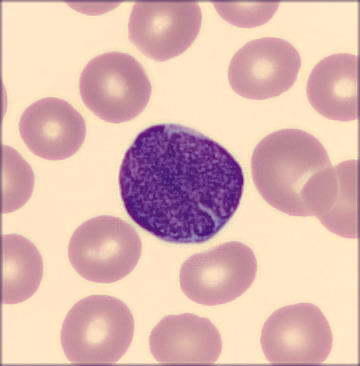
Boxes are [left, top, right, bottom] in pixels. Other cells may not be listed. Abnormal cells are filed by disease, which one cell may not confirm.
Microscope photo of a blood film.
Follicular lymphoma cell: [117, 121, 245, 247]